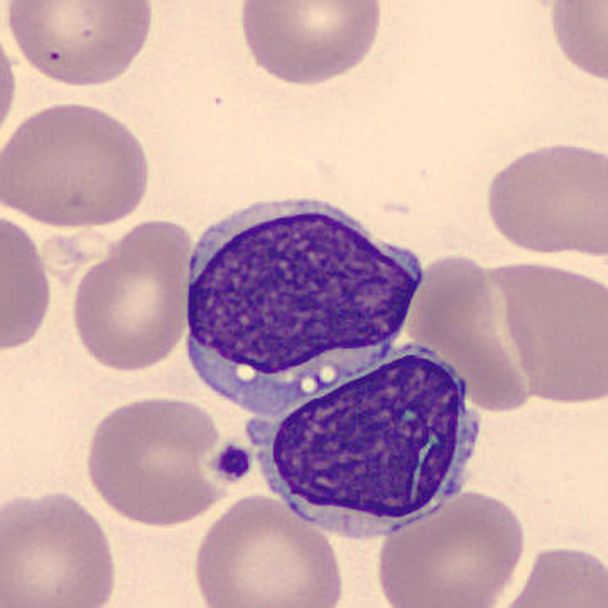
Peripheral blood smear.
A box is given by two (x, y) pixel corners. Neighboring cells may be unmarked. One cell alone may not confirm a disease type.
(186, 197)-(424, 416): marginal zone lymphoma cell
(269, 345)-(477, 540): marginal zone lymphoma cell